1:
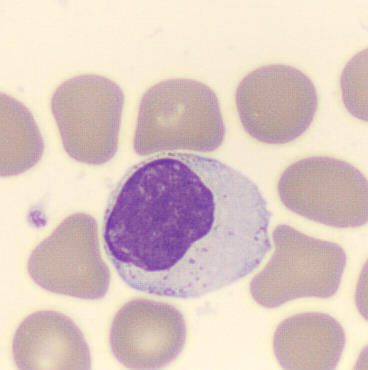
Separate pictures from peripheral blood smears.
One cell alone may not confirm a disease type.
Large granular lymphocyte.
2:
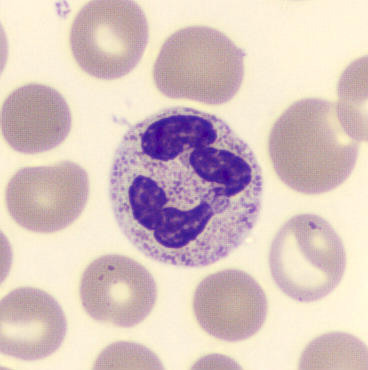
Neutrophil.
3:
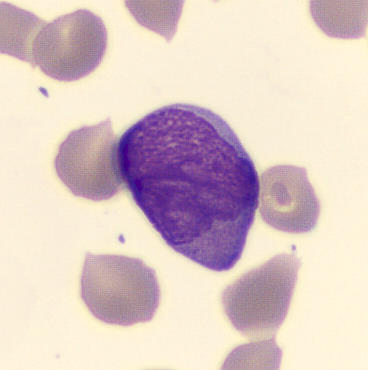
Acute promyelocytic leukemia (AML-M3) cell.
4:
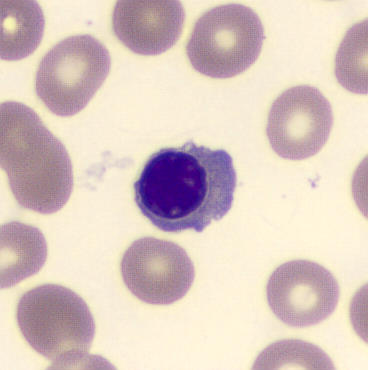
Erythroblast.